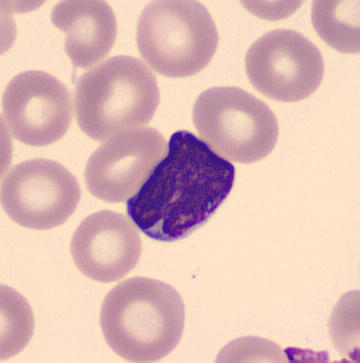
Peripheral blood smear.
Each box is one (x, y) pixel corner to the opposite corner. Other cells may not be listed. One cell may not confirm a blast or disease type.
Chronic lymphocytic leukemia cell: (125, 129) to (236, 243)